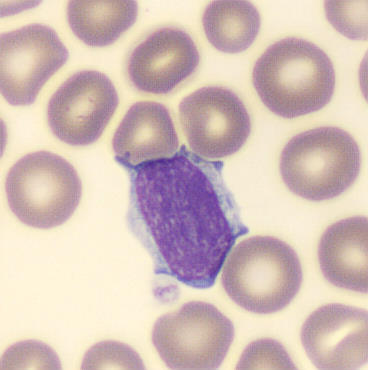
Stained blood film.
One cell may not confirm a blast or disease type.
Hyperbasophilic/activated lymphocyte.